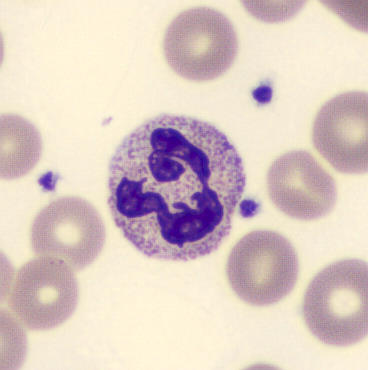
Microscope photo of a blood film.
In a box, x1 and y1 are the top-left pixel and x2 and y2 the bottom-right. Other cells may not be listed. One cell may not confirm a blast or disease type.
x1=104 y1=109 x2=247 y2=265: neutrophil